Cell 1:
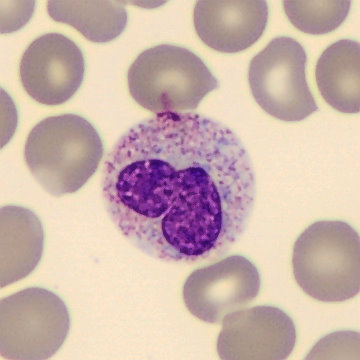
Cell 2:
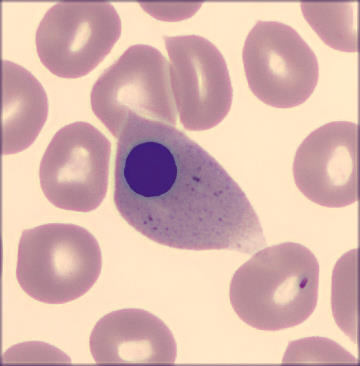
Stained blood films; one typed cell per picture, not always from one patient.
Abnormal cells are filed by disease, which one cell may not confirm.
Cell 1: neutrophil
Cell 2: erythroblast